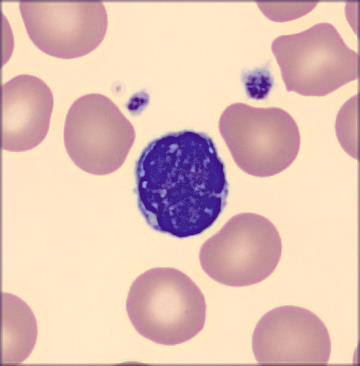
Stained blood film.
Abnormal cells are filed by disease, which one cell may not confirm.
This is a follicular lymphoma cell.